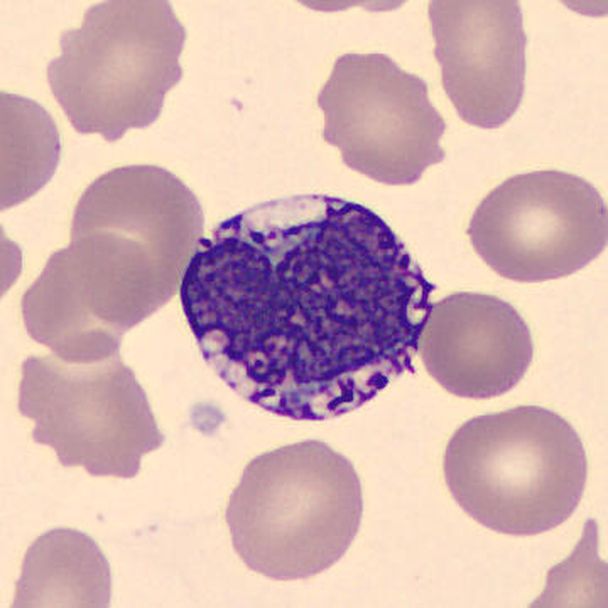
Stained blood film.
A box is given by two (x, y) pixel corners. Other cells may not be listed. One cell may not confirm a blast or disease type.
(178, 191)-(435, 427): basophil